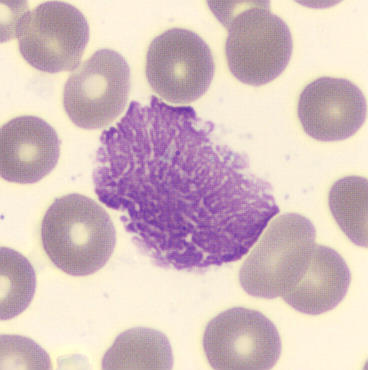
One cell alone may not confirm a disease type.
Stained blood film.
Classified as a lysed cell.